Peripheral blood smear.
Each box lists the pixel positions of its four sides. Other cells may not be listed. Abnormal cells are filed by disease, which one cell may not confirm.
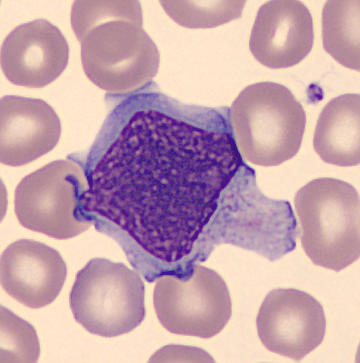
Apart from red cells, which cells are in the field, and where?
Hyperbasophilic/activated lymphocyte: left=76, top=85, right=283, bottom=285